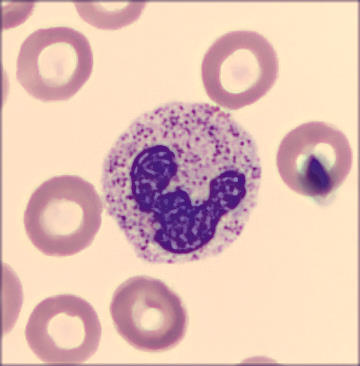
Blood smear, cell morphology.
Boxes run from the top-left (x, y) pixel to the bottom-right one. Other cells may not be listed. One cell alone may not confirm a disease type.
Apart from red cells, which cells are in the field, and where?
Neutrophil: (99, 99) to (261, 267)